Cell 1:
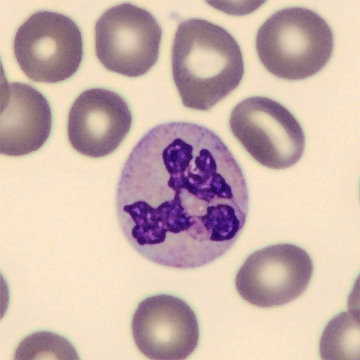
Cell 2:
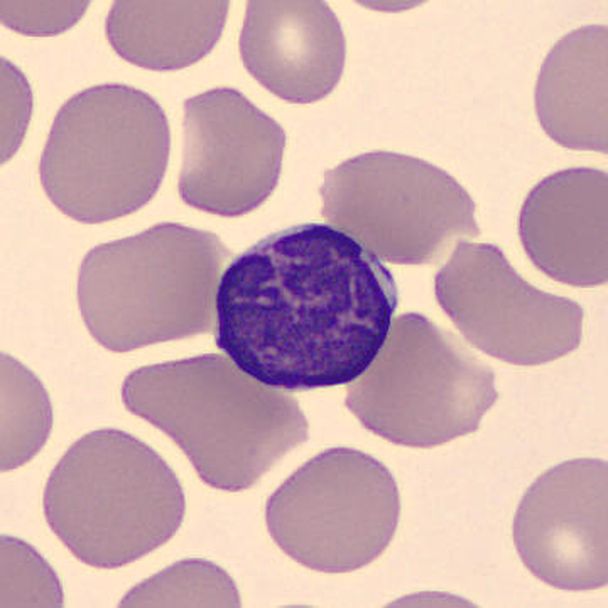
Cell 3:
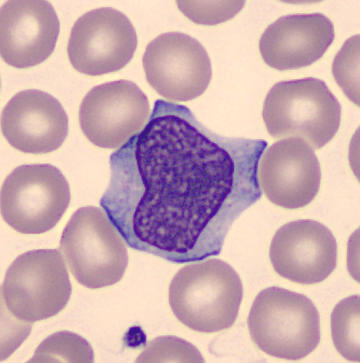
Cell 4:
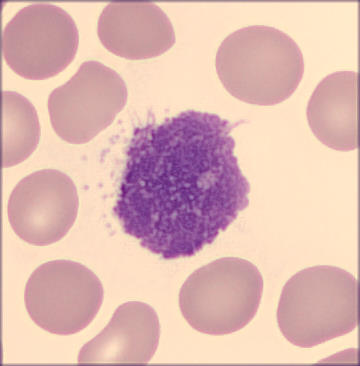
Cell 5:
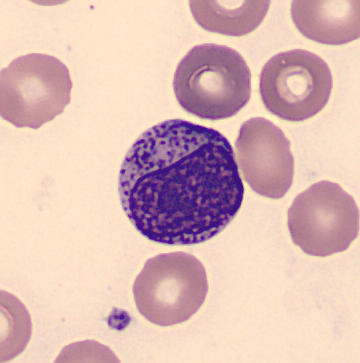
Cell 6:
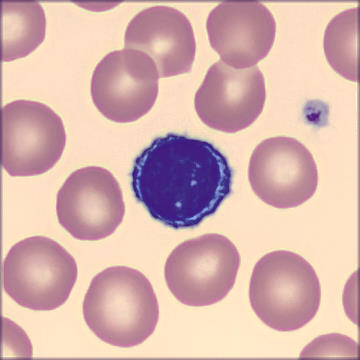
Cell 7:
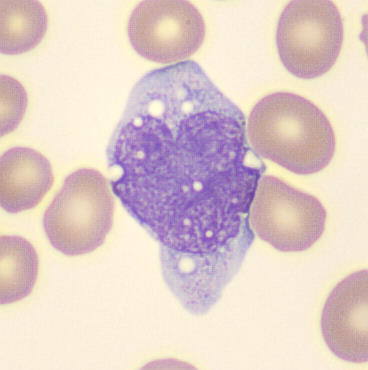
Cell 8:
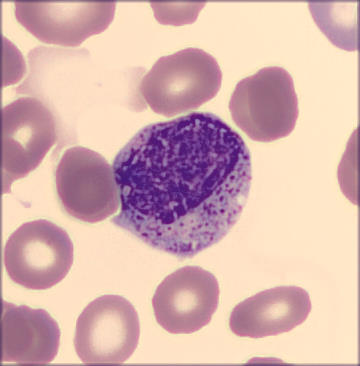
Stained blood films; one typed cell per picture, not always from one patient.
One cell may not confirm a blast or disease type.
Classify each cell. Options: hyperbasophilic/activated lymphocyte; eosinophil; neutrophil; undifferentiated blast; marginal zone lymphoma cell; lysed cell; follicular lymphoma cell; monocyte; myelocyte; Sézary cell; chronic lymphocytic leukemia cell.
Cell 1: neutrophil
Cell 2: chronic lymphocytic leukemia cell
Cell 3: hyperbasophilic/activated lymphocyte
Cell 4: lysed cell
Cell 5: myelocyte
Cell 6: chronic lymphocytic leukemia cell
Cell 7: monocyte
Cell 8: myelocyte